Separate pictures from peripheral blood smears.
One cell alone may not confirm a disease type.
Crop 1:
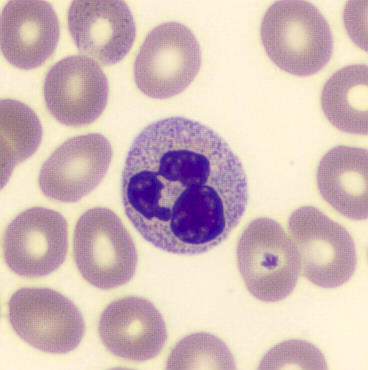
Neutrophil.
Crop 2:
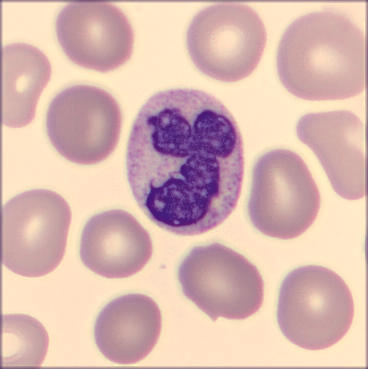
Neutrophil.
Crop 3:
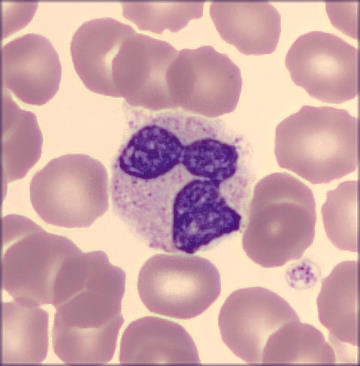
Neutrophil.